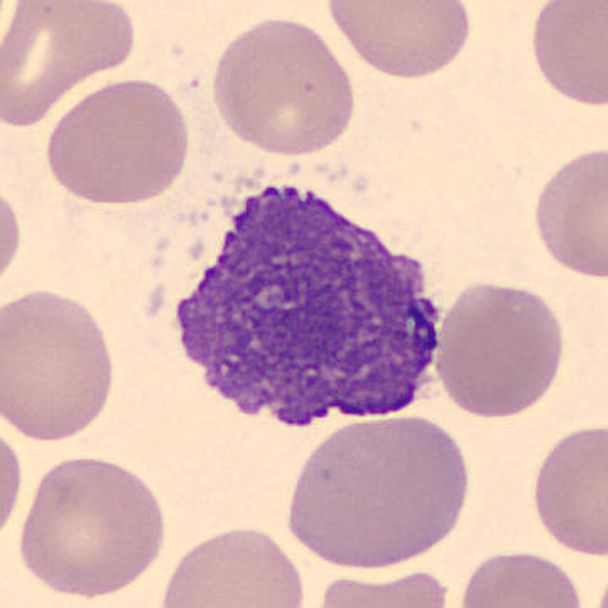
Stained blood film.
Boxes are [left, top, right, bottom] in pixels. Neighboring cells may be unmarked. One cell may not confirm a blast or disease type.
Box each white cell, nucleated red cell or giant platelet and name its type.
Lysed cell: [175, 184, 441, 428]